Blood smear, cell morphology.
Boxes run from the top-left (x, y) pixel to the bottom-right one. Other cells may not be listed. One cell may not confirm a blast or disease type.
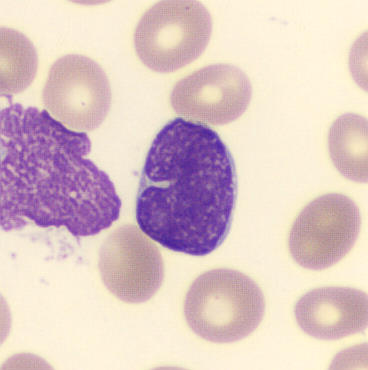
Lysed cell: (1, 100) to (120, 260)
Mantle cell lymphoma cell: (132, 115) to (241, 258)